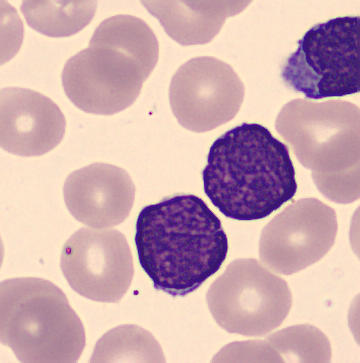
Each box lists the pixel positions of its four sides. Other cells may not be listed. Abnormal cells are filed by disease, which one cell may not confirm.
Stained blood film.
Follicular lymphoma cell: left=132, top=191, right=227, bottom=295
Follicular lymphoma cell: left=199, top=120, right=296, bottom=220